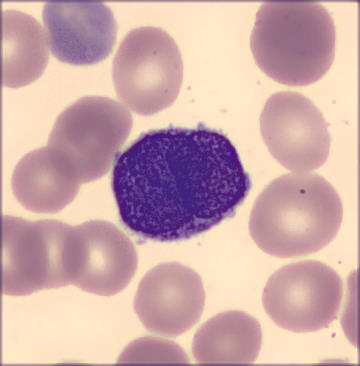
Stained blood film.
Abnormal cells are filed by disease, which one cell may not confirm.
Cell type: acute promyelocytic leukemia (AML-M3) cell.